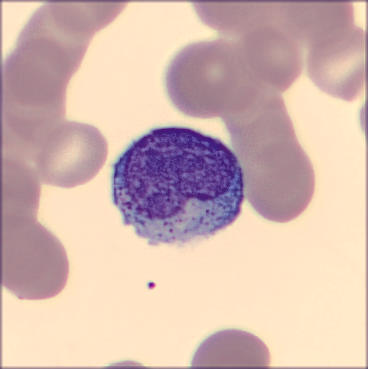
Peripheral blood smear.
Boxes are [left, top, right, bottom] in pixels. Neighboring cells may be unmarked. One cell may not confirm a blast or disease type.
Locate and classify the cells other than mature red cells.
Large granular lymphocyte: [106, 121, 246, 251]